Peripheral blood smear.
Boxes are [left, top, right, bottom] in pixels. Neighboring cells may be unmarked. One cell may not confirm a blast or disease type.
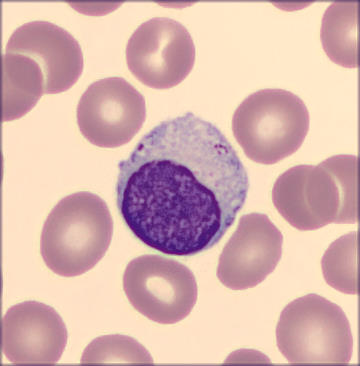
Large granular lymphocyte: [114, 113, 250, 259]